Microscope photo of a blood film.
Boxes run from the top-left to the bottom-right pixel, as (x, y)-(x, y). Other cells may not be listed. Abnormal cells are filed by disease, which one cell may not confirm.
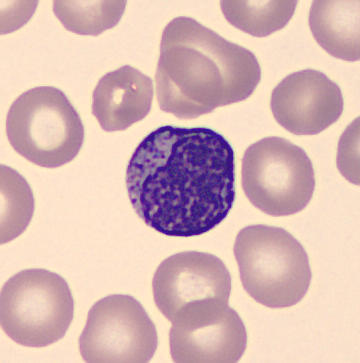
Myelocyte: (125, 122)-(236, 237)